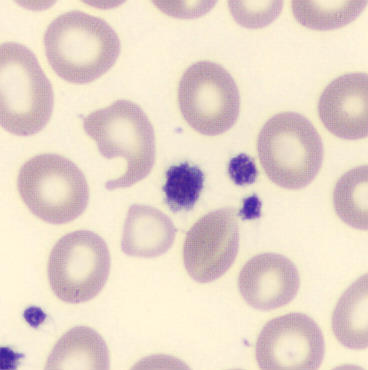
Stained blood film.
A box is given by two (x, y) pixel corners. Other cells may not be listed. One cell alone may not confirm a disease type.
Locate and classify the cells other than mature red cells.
Giant platelet: (149, 133)-(212, 212)